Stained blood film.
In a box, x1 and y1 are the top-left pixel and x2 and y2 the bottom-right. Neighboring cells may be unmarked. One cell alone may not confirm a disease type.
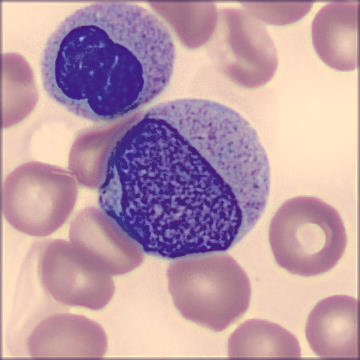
Neutrophil: x1=38 y1=0 x2=175 y2=119
Acute promyelocytic leukemia (AML-M3) cell: x1=98 y1=98 x2=269 y2=259